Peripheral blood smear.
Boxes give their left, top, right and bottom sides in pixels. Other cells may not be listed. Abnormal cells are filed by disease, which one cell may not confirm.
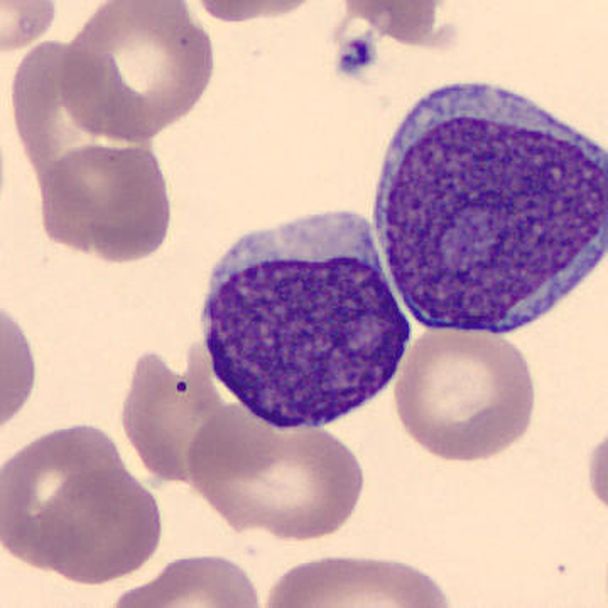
Myeloblast: left=200, top=209, right=410, bottom=429
Myeloblast: left=372, top=80, right=607, bottom=335